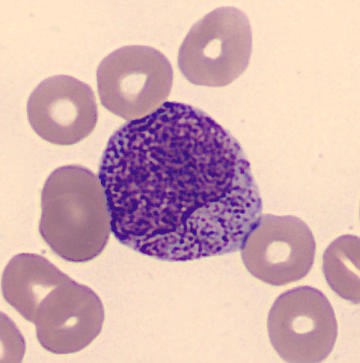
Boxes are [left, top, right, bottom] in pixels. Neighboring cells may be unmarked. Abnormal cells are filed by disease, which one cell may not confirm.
Peripheral blood smear.
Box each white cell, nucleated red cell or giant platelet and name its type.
Promyelocyte: [96, 100, 262, 265]